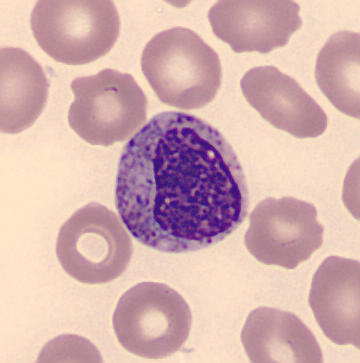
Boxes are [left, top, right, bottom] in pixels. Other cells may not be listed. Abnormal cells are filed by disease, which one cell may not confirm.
Stained blood film.
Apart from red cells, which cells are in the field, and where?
Myelocyte: [112, 109, 249, 256]